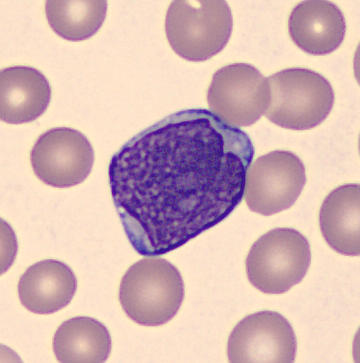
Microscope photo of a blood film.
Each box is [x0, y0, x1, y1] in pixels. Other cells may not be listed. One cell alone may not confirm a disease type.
Lymphoblast: [106, 103, 252, 257]